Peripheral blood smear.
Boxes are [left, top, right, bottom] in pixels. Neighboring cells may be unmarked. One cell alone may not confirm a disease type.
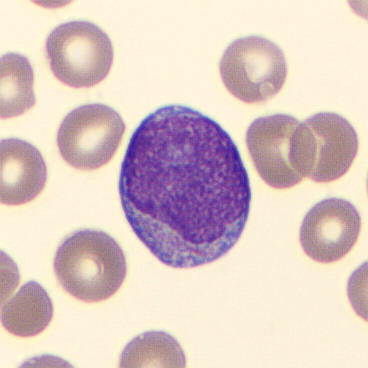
Myeloblast: [112, 100, 256, 272]